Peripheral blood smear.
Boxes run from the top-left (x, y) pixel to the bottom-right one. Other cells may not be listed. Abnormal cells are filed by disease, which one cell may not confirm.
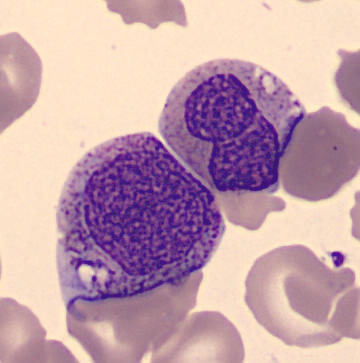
Promyelocyte: (53, 128) to (222, 353)